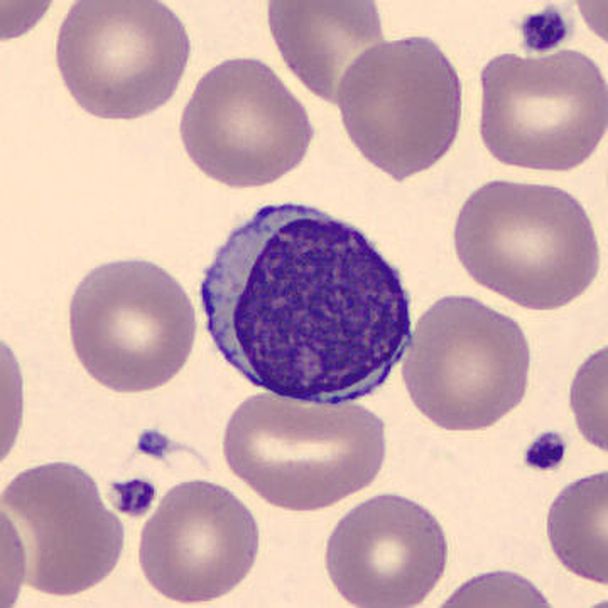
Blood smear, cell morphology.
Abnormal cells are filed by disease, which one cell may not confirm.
Lymphocyte.